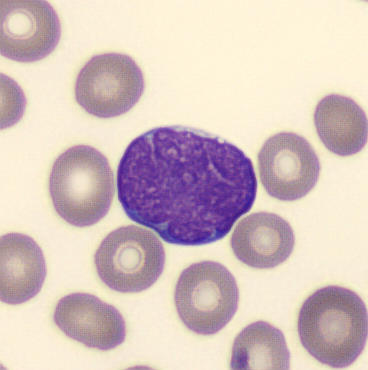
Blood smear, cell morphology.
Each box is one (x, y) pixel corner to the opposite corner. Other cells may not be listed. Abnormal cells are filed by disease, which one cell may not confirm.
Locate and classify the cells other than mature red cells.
Lymphoblast: (114, 120) to (259, 248)